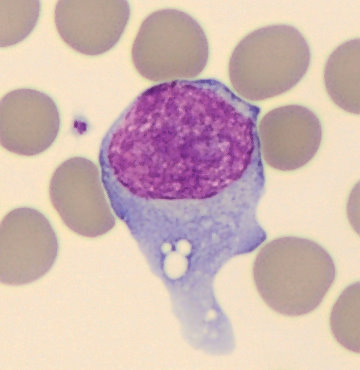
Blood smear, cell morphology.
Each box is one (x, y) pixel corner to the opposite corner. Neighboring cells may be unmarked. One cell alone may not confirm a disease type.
(96, 74) to (267, 295): chronic lymphocytic leukemia cell